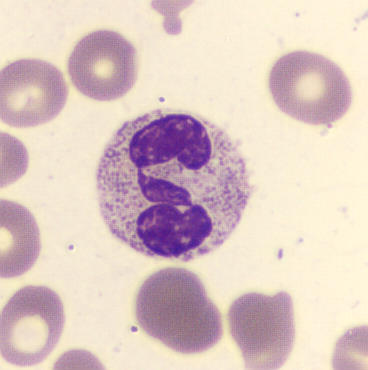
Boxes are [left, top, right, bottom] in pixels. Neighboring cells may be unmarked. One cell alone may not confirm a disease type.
Peripheral blood smear.
Neutrophil: [92, 107, 254, 263]